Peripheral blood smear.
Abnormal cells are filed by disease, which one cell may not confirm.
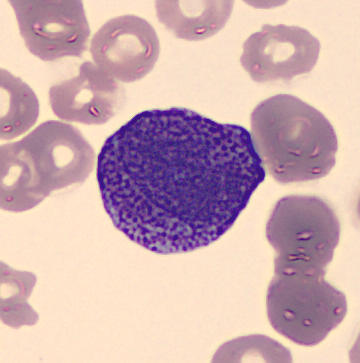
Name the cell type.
This is an acute promyelocytic leukemia (AML-M3) cell.